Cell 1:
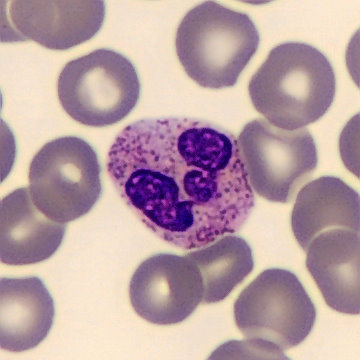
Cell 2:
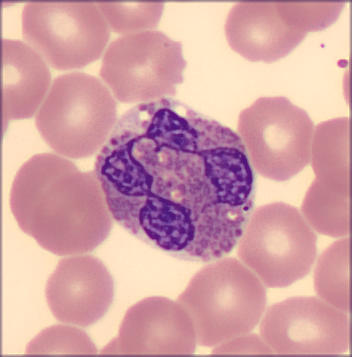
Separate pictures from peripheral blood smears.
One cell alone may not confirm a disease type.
Cell 1: neutrophil
Cell 2: eosinophil